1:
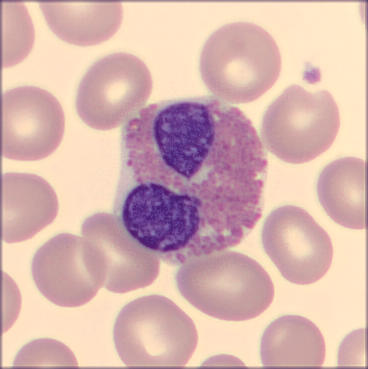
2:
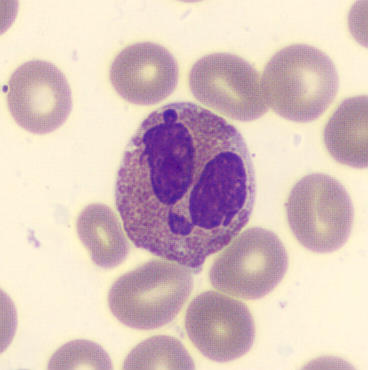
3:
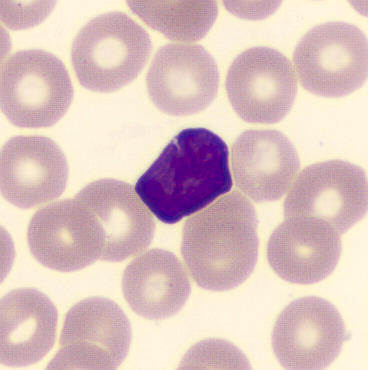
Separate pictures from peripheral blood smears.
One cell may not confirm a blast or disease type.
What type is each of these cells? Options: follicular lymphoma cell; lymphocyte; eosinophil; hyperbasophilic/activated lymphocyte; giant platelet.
1: eosinophil
2: eosinophil
3: follicular lymphoma cell